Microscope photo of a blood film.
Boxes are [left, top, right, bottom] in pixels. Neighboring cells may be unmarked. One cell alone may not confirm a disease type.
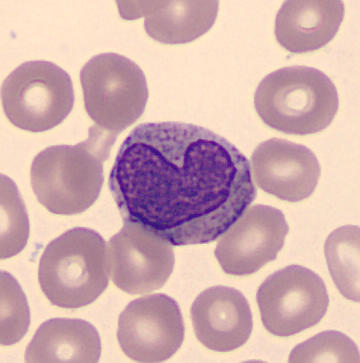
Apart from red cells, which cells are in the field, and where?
Metamyelocyte: [107, 119, 256, 247]